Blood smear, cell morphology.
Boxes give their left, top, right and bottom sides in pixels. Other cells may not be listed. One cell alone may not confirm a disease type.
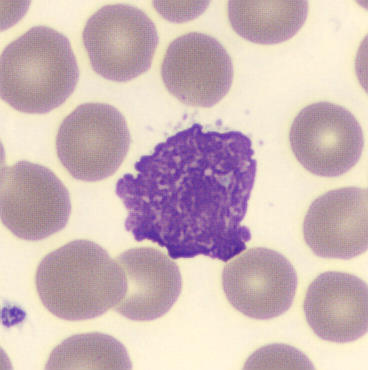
Lysed cell: left=115, top=116, right=260, bottom=264